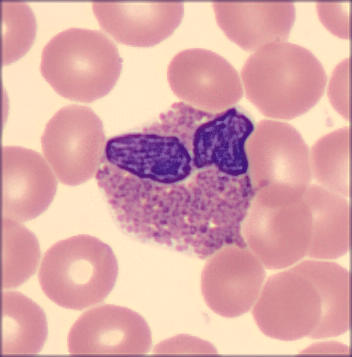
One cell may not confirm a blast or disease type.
Stained blood film.
Eosinophil.